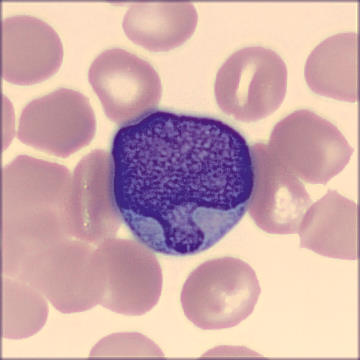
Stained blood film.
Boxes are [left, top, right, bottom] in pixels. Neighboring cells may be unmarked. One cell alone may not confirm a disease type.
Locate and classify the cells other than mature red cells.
Myeloblast: [107, 106, 258, 257]